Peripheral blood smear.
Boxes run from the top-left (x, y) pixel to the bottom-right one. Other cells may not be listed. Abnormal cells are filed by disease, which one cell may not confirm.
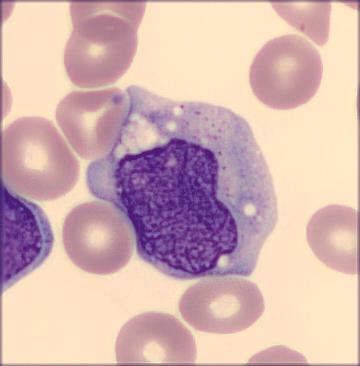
(89, 89) to (274, 282): monocyte